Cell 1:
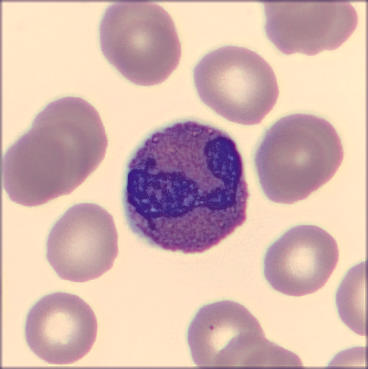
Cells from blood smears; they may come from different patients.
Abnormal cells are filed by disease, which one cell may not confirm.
Eosinophil.
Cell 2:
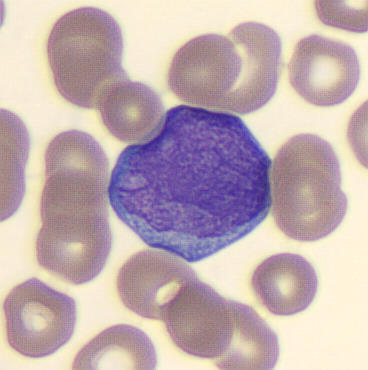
Myeloblast.